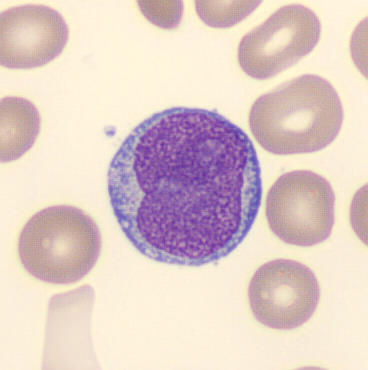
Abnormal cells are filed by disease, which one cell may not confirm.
Blood smear, cell morphology.
Monoblast.